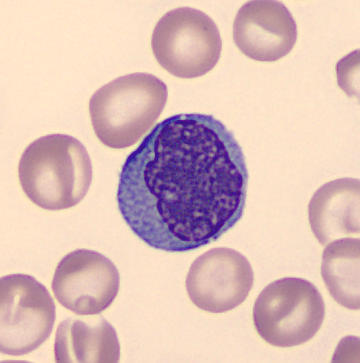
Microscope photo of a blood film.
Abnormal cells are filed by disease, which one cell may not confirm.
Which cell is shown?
Hyperbasophilic/activated lymphocyte.